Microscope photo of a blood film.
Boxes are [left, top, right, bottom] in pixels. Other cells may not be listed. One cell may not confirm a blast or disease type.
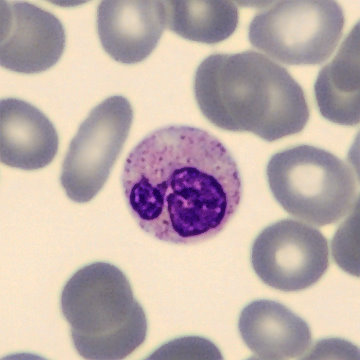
Neutrophil: [121, 120, 245, 248]